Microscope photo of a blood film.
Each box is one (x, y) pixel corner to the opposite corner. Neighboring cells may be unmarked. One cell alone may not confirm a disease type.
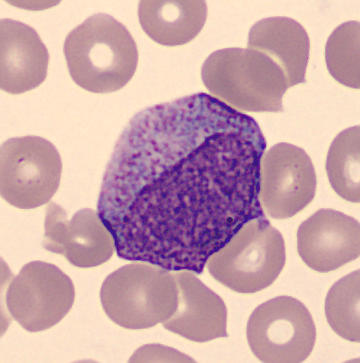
(95, 90) to (269, 274): promyelocyte